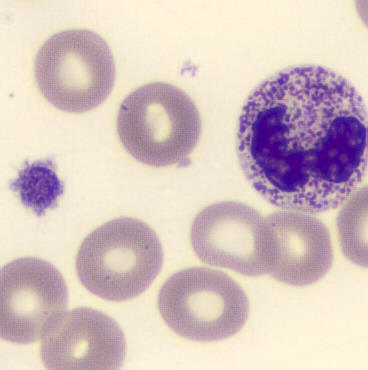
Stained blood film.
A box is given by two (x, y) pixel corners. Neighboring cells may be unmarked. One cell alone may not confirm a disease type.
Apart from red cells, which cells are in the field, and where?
Giant platelet: (0, 128)-(132, 281)
Neutrophil: (221, 58)-(368, 207)